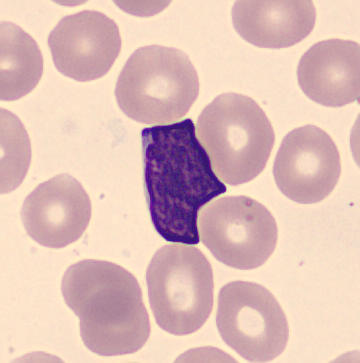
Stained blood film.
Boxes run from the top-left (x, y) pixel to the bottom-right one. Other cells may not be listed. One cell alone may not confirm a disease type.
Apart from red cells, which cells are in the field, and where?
Follicular lymphoma cell: (140, 117) to (223, 244)